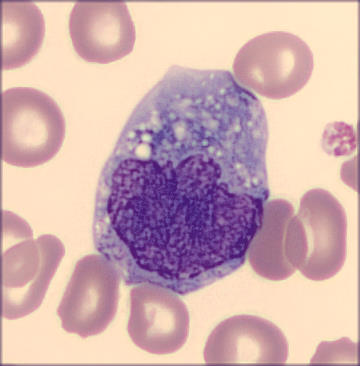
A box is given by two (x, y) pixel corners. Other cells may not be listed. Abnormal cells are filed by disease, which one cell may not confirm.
Microscope photo of a blood film.
Monocyte: (92, 62)-(271, 295)